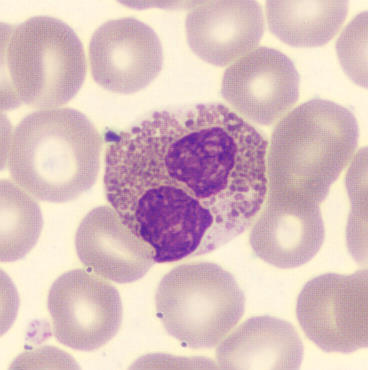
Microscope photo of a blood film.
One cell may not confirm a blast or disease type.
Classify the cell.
Eosinophil.